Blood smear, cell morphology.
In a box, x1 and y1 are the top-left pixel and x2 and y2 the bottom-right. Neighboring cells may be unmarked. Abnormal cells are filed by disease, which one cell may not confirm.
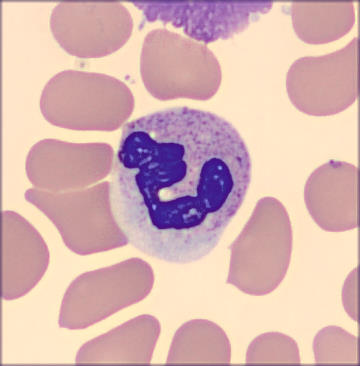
Neutrophil: x1=114 y1=104 x2=254 y2=265